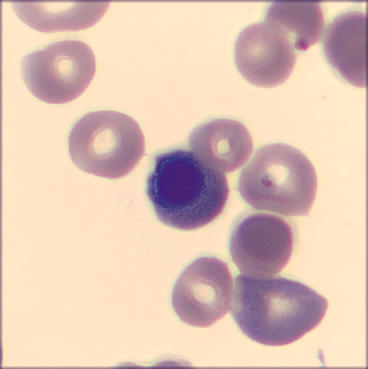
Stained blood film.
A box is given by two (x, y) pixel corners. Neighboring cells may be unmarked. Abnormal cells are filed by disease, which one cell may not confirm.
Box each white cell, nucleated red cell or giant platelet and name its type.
Erythroblast: (142, 147)-(228, 230)